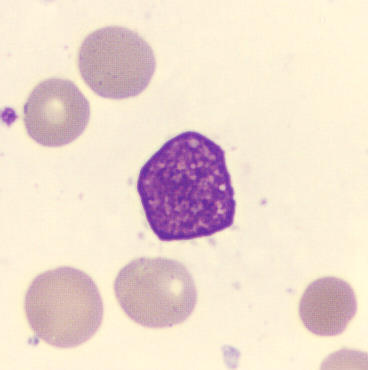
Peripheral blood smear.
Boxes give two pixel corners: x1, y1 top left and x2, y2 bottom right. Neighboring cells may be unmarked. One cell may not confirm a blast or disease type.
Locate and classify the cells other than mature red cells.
Lysed cell: x1=135 y1=127 x2=239 y2=243